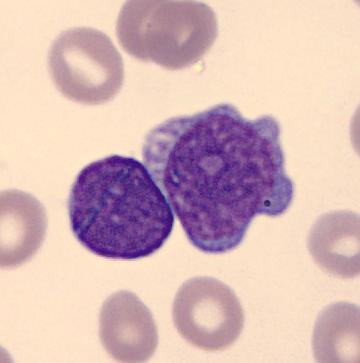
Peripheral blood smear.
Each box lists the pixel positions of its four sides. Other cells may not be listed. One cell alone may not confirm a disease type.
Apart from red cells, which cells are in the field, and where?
Lymphoblast: left=65, top=152, right=173, bottom=262
Lymphoblast: left=172, top=112, right=271, bottom=240